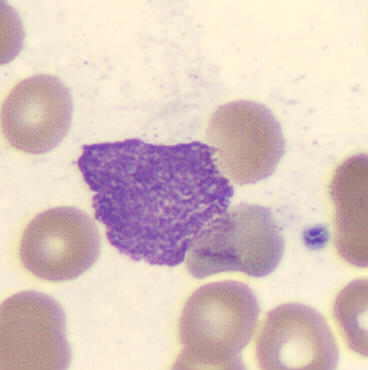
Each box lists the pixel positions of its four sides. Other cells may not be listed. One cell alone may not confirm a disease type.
Peripheral blood smear.
Lysed cell: left=76, top=134, right=234, bottom=269